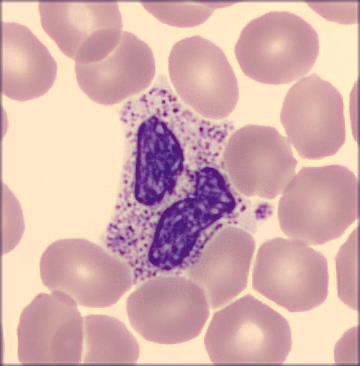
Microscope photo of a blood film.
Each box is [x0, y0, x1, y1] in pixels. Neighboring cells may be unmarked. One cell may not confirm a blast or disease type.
Neutrophil: [104, 85, 239, 283]